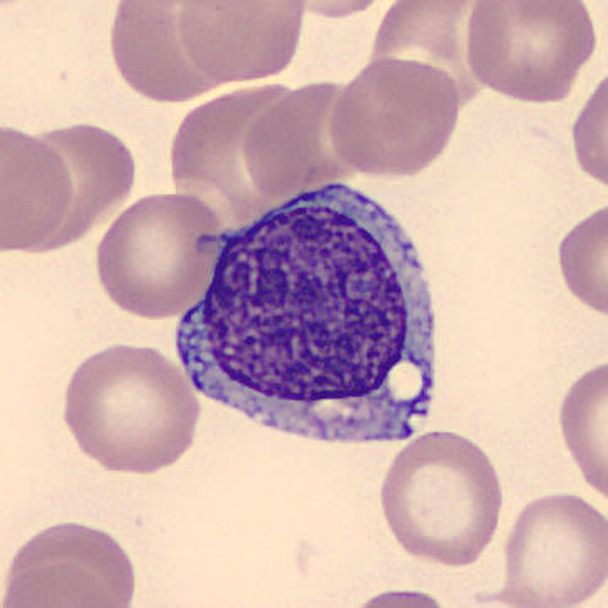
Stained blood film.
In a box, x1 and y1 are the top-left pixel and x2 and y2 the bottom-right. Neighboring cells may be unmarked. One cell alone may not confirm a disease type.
Myeloblast: x1=173 y1=180 x2=439 y2=443